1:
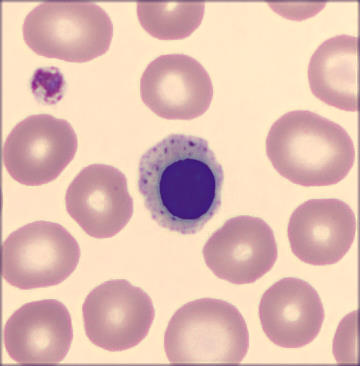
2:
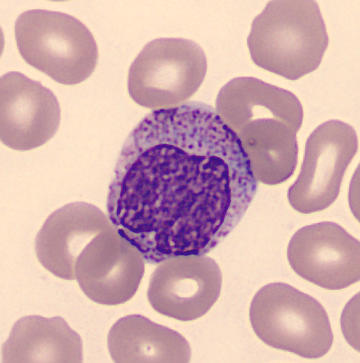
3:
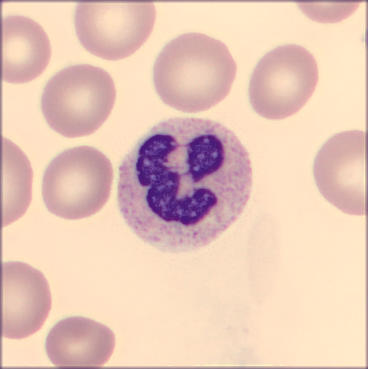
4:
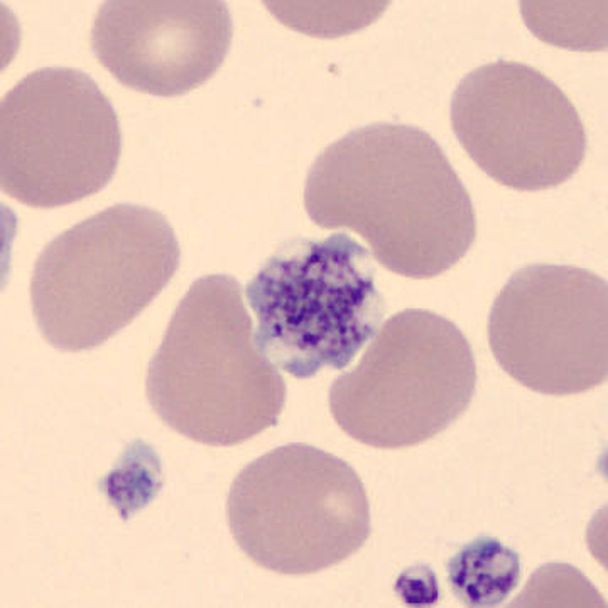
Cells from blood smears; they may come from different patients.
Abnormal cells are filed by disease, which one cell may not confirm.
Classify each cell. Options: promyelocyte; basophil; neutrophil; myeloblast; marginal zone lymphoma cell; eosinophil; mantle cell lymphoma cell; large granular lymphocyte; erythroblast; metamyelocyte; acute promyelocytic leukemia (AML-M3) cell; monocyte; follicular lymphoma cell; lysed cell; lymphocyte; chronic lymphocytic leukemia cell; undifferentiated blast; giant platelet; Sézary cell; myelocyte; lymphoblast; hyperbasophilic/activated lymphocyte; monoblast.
1: erythroblast
2: myelocyte
3: neutrophil
4: giant platelet